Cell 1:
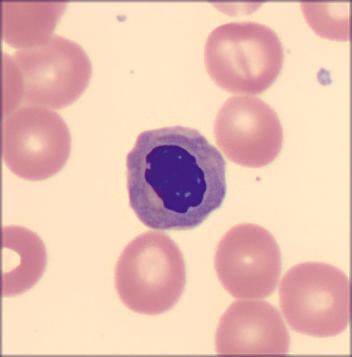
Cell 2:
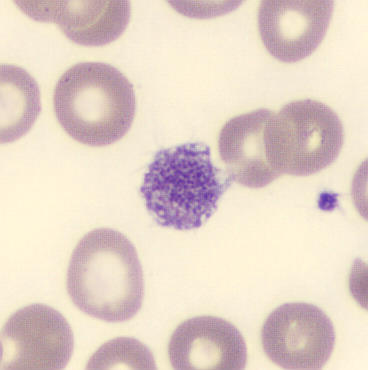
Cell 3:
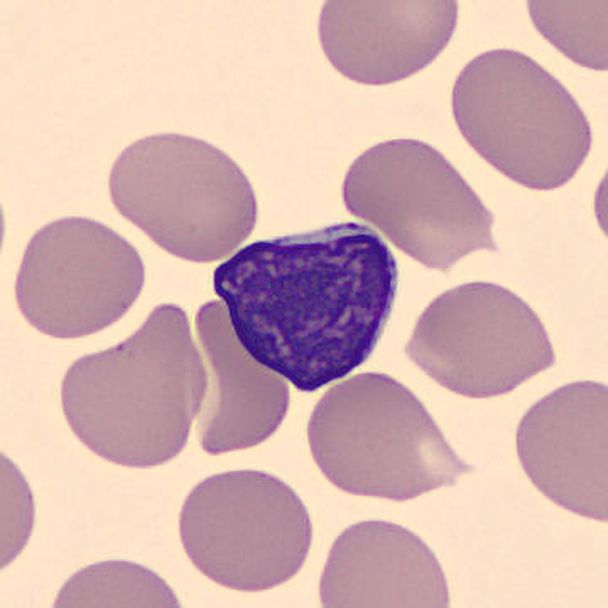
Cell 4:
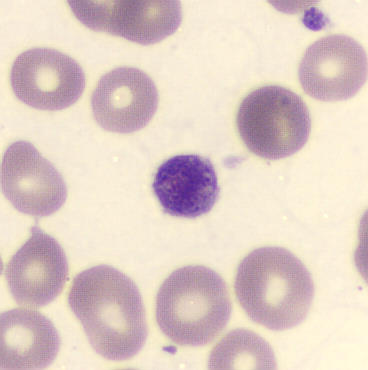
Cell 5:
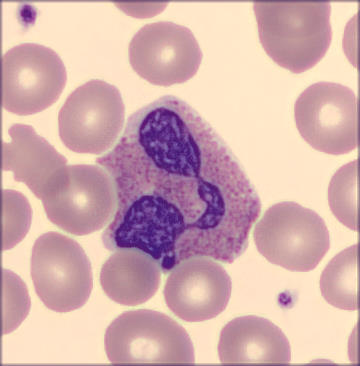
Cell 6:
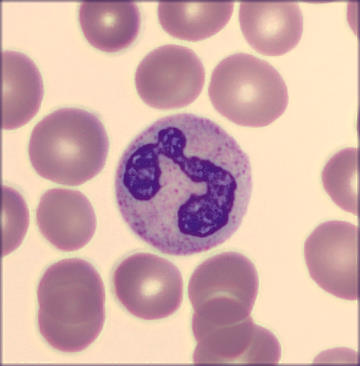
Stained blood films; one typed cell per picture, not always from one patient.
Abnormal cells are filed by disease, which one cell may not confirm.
Cell 1: erythroblast
Cell 2: giant platelet
Cell 3: chronic lymphocytic leukemia cell
Cell 4: giant platelet
Cell 5: eosinophil
Cell 6: neutrophil